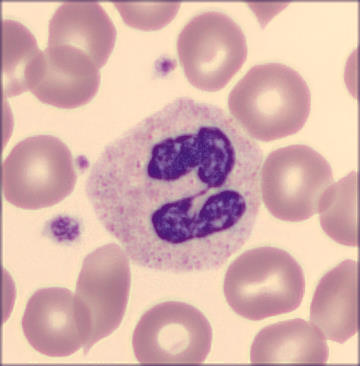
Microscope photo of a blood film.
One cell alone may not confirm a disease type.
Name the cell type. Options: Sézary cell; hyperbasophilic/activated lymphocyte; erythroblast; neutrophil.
The cell is a neutrophil.